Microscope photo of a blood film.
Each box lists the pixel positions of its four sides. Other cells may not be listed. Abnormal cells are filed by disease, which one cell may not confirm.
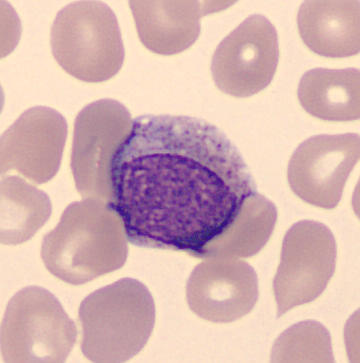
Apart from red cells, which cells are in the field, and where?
Myelocyte: left=100, top=113, right=271, bottom=258